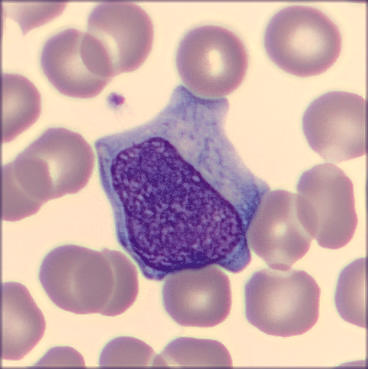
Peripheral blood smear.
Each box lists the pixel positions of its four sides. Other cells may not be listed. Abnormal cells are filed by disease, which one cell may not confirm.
Hyperbasophilic/activated lymphocyte: left=96, top=85, right=263, bottom=285